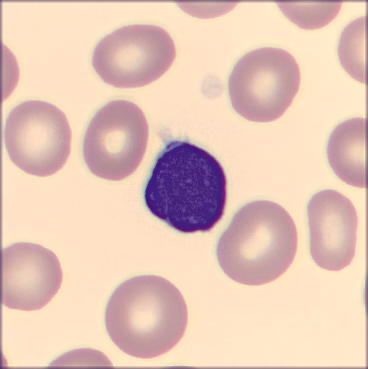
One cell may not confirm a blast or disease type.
Peripheral blood smear.
Follicular lymphoma cell.